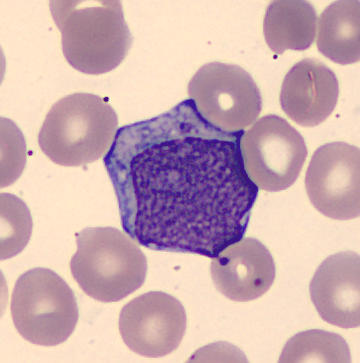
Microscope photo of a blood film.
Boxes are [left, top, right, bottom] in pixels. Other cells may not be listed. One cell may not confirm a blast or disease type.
[103, 99, 258, 259]: myeloblast